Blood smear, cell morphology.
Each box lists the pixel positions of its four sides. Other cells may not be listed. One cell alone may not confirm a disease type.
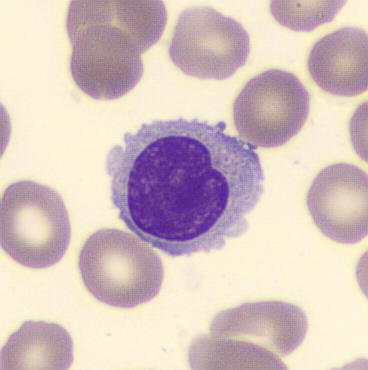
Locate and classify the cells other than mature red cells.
Lymphocyte: left=104, top=115, right=265, bottom=259